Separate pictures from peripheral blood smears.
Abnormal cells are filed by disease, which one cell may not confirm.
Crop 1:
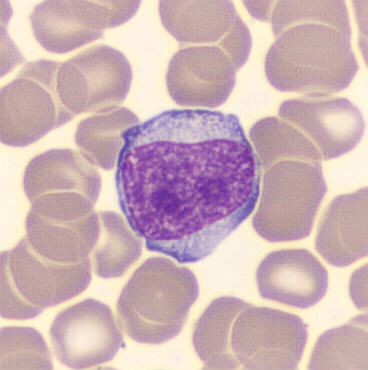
Hyperbasophilic/activated lymphocyte.
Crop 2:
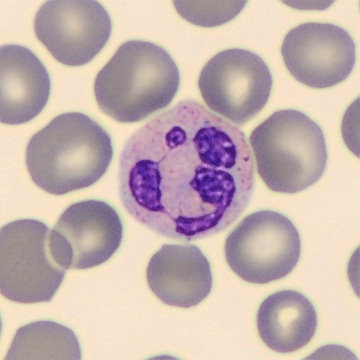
Neutrophil.